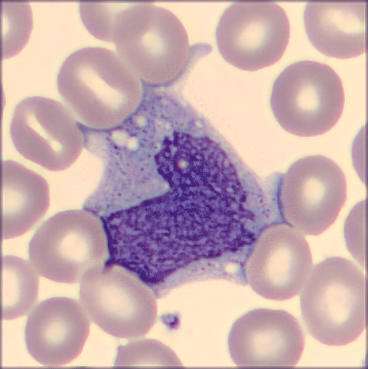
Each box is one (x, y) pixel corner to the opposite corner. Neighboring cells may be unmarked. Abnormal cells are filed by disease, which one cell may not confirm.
Peripheral blood smear.
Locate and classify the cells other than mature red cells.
Monocyte: (82, 86) to (267, 296)